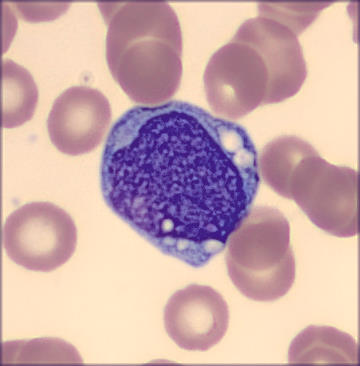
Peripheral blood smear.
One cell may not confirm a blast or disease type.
Myeloblast.